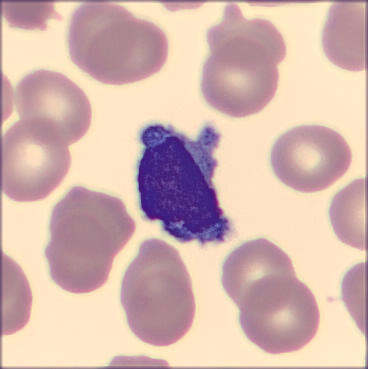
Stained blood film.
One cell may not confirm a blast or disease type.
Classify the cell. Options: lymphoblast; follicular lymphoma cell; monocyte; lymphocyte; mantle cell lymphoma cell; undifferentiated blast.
Lymphocyte.